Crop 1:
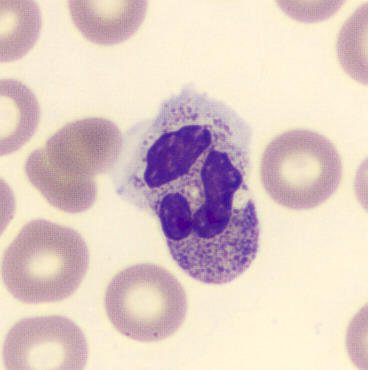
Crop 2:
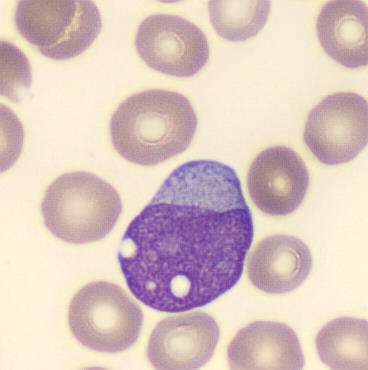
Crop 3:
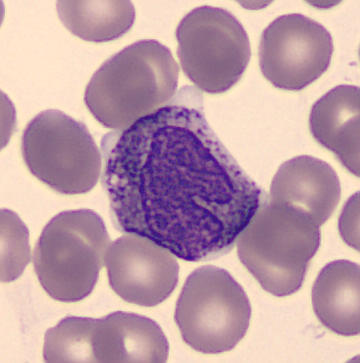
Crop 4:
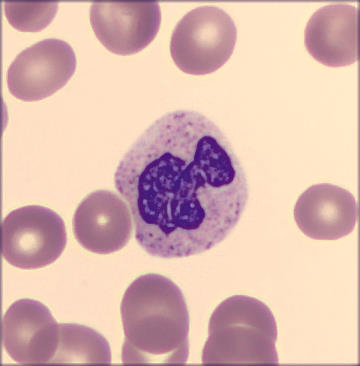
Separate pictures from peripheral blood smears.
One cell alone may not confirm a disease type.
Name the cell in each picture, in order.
Crop 1: neutrophil
Crop 2: undifferentiated blast
Crop 3: metamyelocyte
Crop 4: neutrophil